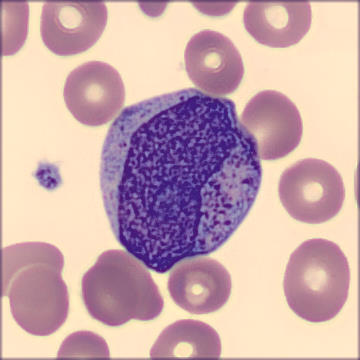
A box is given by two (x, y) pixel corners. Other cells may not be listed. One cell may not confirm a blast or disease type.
Stained blood film.
(97, 87)-(263, 269): acute promyelocytic leukemia (AML-M3) cell